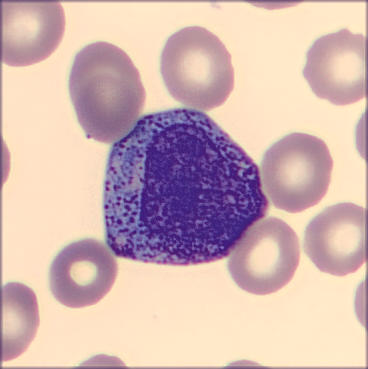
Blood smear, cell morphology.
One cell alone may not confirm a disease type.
Myelocyte.